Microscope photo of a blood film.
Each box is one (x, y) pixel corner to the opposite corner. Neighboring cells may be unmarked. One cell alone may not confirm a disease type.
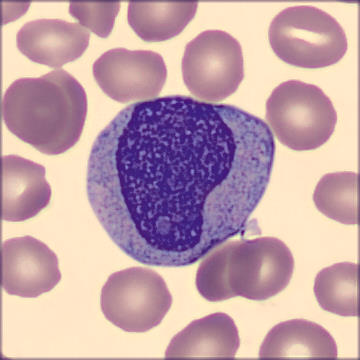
Acute promyelocytic leukemia (AML-M3) cell: (84, 94) to (272, 269)